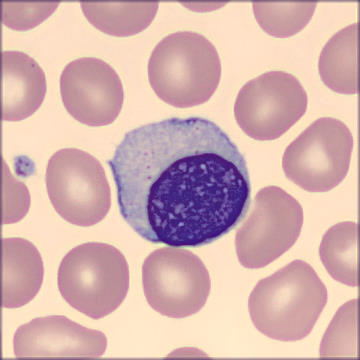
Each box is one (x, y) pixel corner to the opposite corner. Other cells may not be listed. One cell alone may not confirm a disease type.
Peripheral blood smear.
(109, 114) to (253, 250): large granular lymphocyte